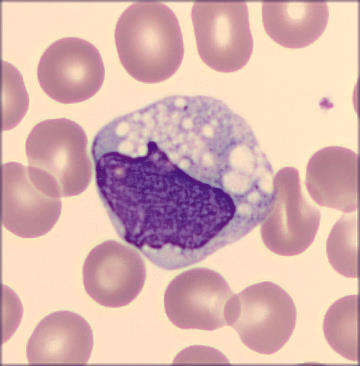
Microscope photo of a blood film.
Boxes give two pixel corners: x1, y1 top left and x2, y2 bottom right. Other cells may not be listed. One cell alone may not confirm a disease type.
Monocyte: x1=90 y1=91 x2=274 y2=272